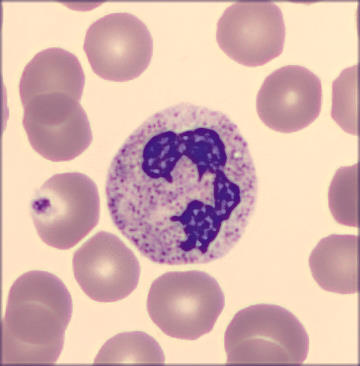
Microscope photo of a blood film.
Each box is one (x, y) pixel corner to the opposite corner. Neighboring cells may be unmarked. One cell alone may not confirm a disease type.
(103, 101) to (258, 267): neutrophil